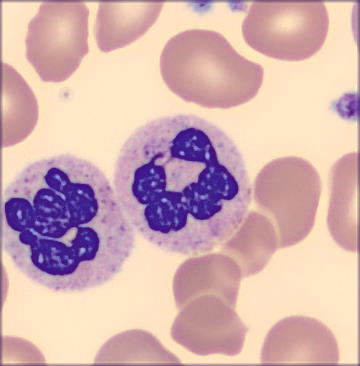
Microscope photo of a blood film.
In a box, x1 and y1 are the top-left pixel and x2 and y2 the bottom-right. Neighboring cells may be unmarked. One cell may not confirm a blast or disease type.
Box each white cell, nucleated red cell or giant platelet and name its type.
Neutrophil: x1=0 y1=153 x2=134 y2=295
Neutrophil: x1=112 y1=113 x2=252 y2=258